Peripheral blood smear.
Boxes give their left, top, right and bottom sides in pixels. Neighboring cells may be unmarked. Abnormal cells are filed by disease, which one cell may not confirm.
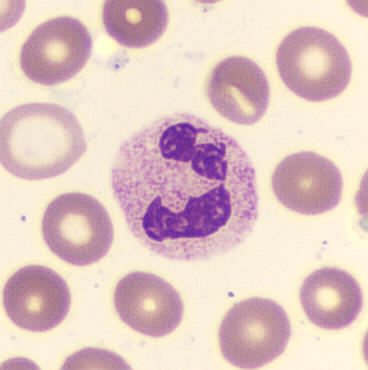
Neutrophil: left=109, top=110, right=261, bottom=263